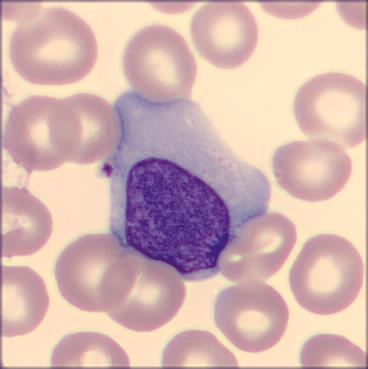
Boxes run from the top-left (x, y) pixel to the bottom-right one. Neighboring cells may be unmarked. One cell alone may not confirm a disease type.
Stained blood film.
Hyperbasophilic/activated lymphocyte: (103, 90) to (266, 283)